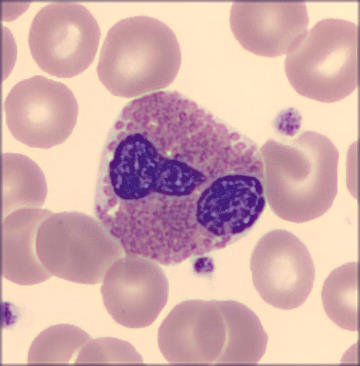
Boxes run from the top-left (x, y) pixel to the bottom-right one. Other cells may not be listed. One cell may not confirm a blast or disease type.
Stained blood film.
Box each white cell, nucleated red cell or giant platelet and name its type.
Eosinophil: (91, 89) to (264, 266)